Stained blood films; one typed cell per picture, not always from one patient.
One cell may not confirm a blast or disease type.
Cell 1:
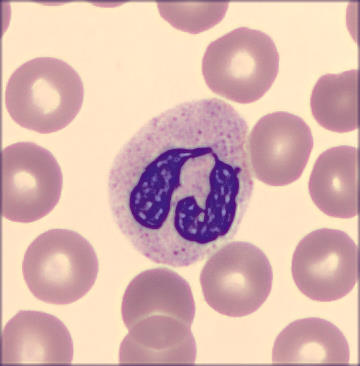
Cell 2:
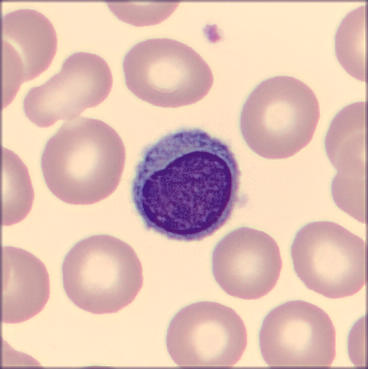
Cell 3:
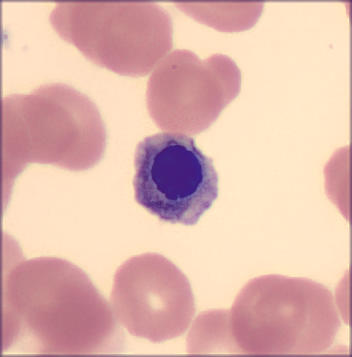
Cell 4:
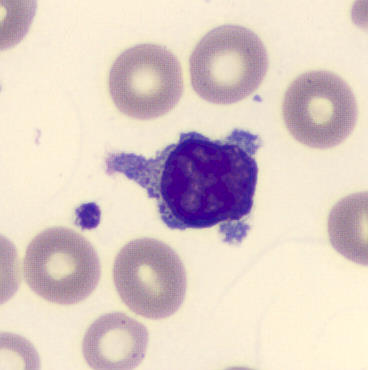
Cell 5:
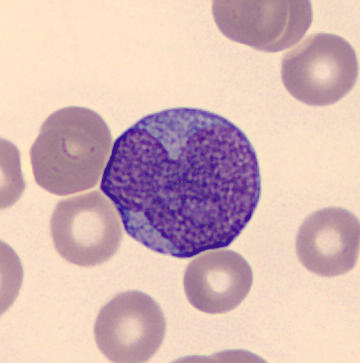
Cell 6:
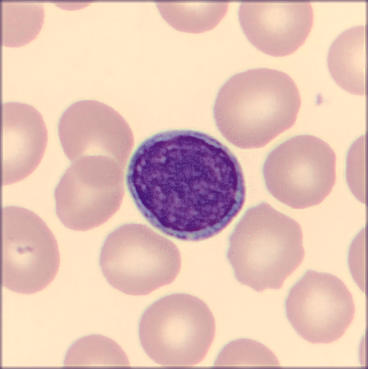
Cell 1: neutrophil
Cell 2: lymphocyte
Cell 3: erythroblast
Cell 4: lymphocyte
Cell 5: myeloblast
Cell 6: lymphocyte